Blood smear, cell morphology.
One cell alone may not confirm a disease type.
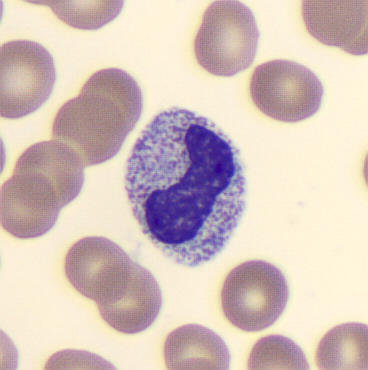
Cell type: metamyelocyte.